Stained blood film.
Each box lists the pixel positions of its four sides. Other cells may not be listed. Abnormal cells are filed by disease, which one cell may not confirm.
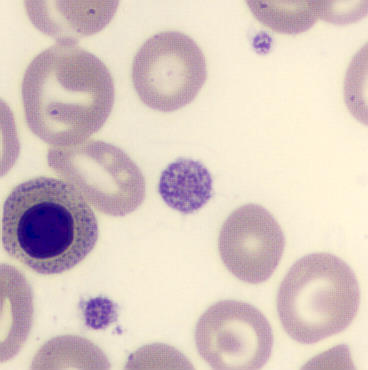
Erythroblast: left=0, top=175, right=100, bottom=276